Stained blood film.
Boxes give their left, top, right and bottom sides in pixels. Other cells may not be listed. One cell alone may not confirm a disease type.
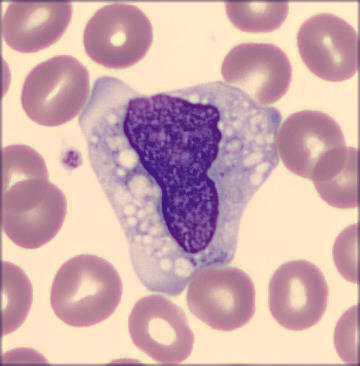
left=89, top=79, right=278, bottom=295: monocyte